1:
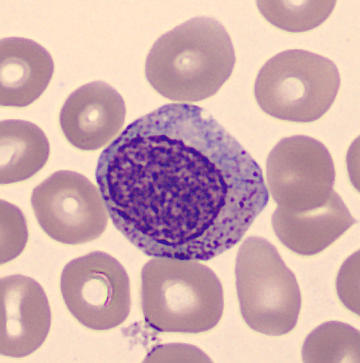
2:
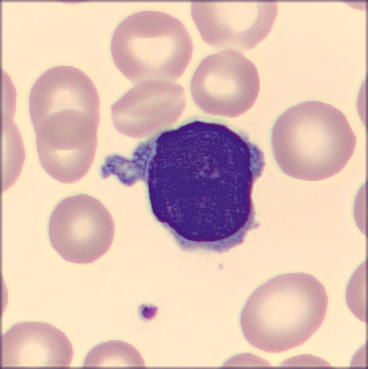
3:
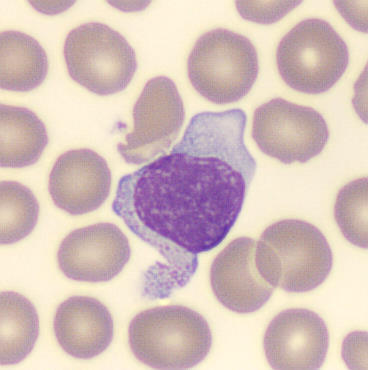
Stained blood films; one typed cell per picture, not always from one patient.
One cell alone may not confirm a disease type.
1: myelocyte
2: Sézary cell
3: large granular lymphocyte